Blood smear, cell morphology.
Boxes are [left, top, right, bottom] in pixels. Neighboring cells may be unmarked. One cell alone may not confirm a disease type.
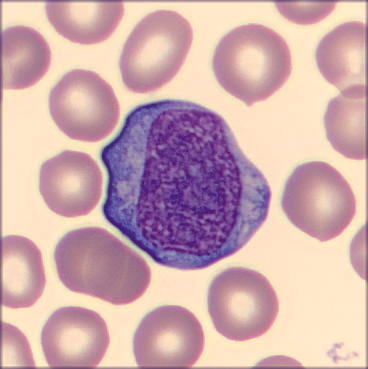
[97, 98, 270, 272]: hyperbasophilic/activated lymphocyte